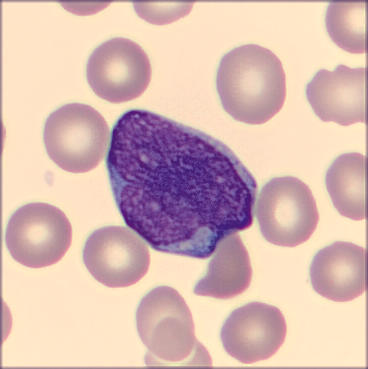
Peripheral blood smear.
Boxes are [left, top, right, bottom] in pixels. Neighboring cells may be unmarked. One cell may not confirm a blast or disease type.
Lymphoblast: [103, 106, 257, 259]